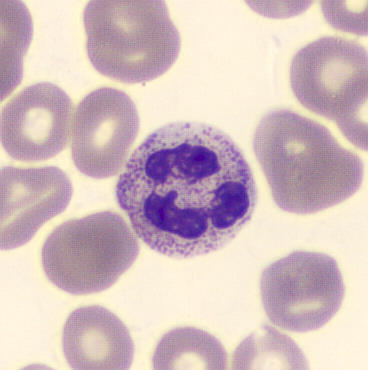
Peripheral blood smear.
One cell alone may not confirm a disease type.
Classified as a neutrophil.